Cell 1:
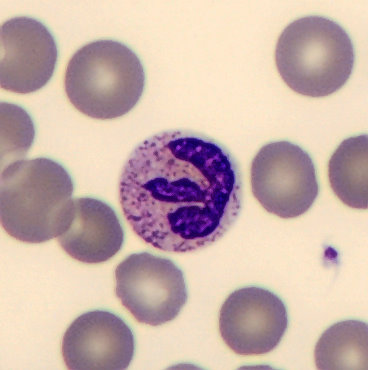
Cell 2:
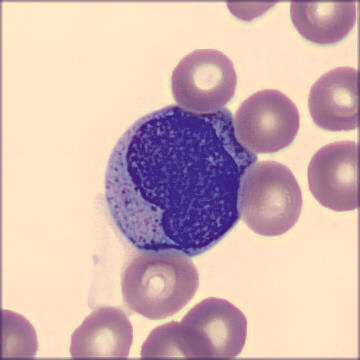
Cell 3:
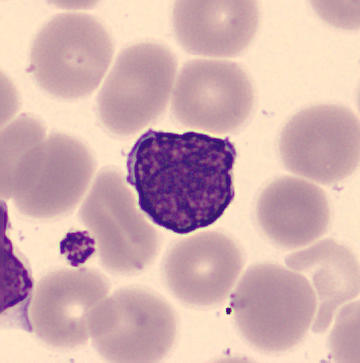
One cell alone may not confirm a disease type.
Stained blood films; one typed cell per picture, not always from one patient.
Cell 1: neutrophil
Cell 2: acute promyelocytic leukemia (AML-M3) cell
Cell 3: Sézary cell